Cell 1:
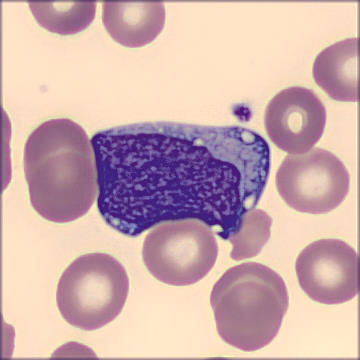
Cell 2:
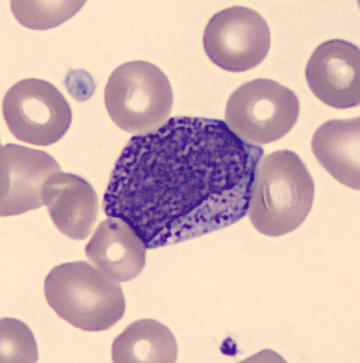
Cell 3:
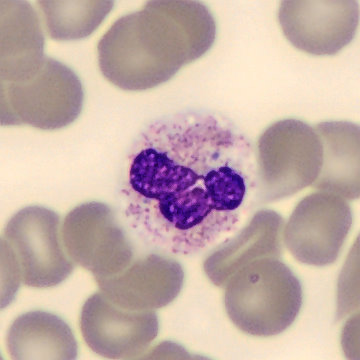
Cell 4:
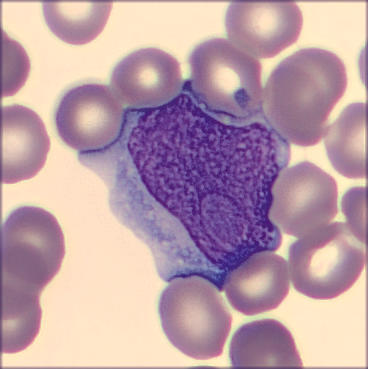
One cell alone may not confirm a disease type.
Cells from blood smears; they may come from different patients.
Cell 1: lymphoblast
Cell 2: large granular lymphocyte
Cell 3: neutrophil
Cell 4: lymphoblast